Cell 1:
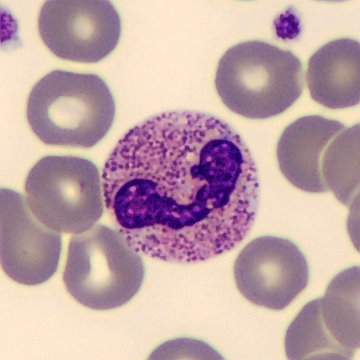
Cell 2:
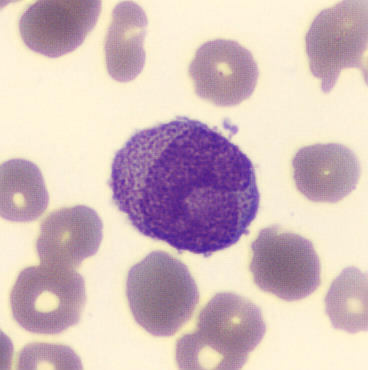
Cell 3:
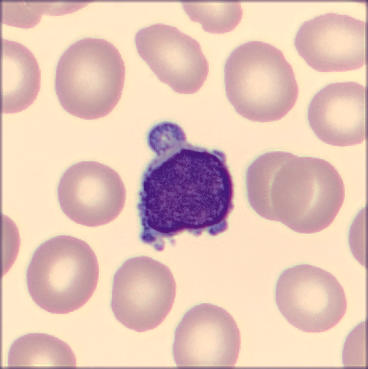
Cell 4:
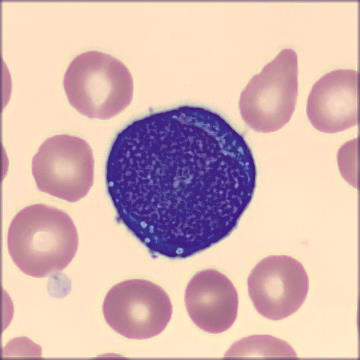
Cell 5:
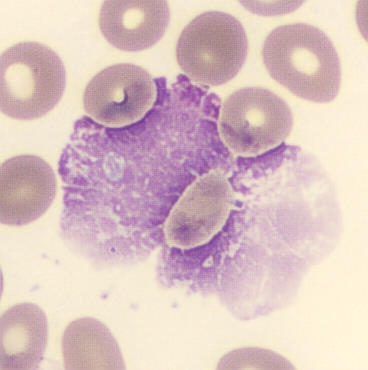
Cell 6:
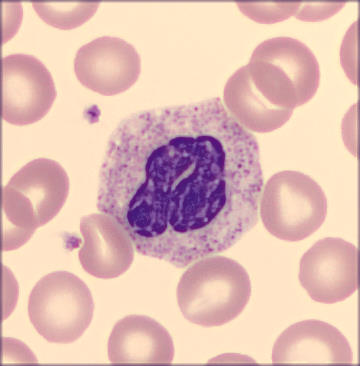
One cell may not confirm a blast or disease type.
Stained blood films; one typed cell per picture, not always from one patient.
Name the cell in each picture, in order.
Cell 1: neutrophil
Cell 2: acute promyelocytic leukemia (AML-M3) cell
Cell 3: lymphocyte
Cell 4: acute promyelocytic leukemia (AML-M3) cell
Cell 5: lysed cell
Cell 6: neutrophil